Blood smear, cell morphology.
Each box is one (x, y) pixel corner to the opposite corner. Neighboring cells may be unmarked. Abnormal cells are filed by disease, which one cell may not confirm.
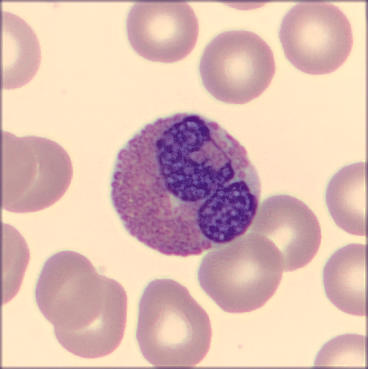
(108, 108) to (260, 257): eosinophil